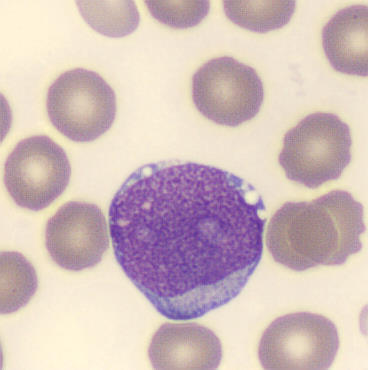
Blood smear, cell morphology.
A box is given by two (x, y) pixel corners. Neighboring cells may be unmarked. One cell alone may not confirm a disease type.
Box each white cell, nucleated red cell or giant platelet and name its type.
Undifferentiated blast: (104, 153)-(267, 320)